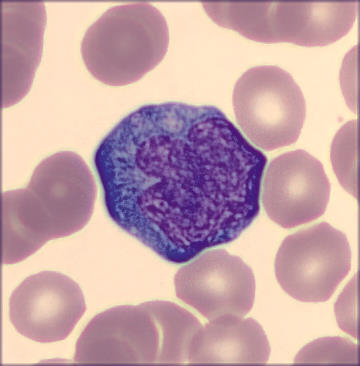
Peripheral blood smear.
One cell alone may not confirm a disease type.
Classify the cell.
Hyperbasophilic/activated lymphocyte.